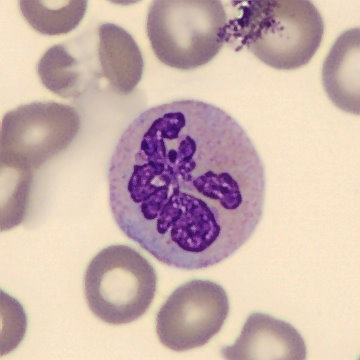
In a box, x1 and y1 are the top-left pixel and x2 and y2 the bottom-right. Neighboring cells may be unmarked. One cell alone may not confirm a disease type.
Peripheral blood smear.
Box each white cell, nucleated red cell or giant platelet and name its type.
Neutrophil: x1=102 y1=96 x2=270 y2=271